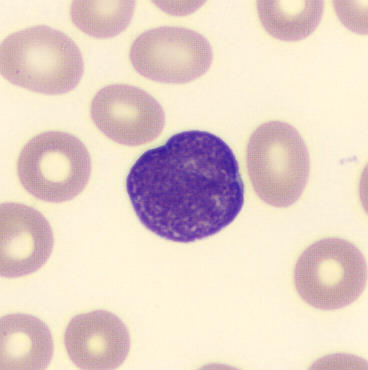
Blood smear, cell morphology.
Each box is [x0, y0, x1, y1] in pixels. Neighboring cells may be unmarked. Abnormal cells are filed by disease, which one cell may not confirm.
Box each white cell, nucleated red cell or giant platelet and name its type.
Mantle cell lymphoma cell: [124, 126, 247, 245]